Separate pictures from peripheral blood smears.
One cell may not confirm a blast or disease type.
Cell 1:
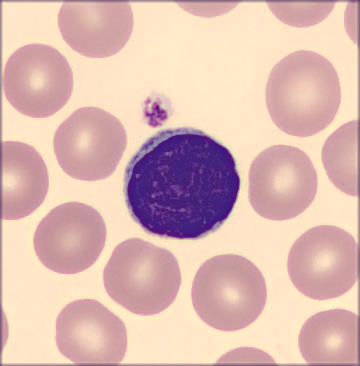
Lymphocyte.
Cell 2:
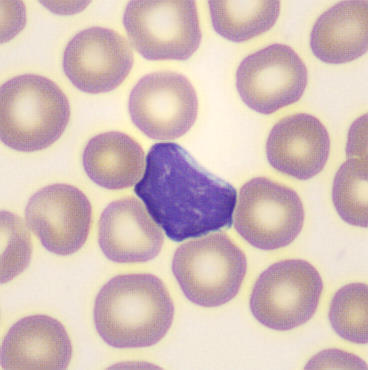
Chronic lymphocytic leukemia cell.
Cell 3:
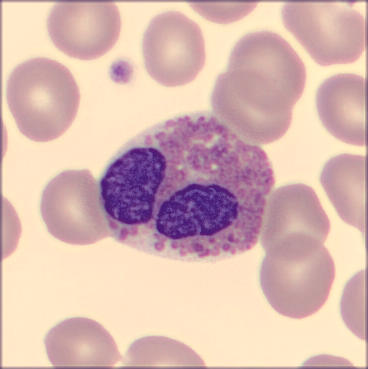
Eosinophil.
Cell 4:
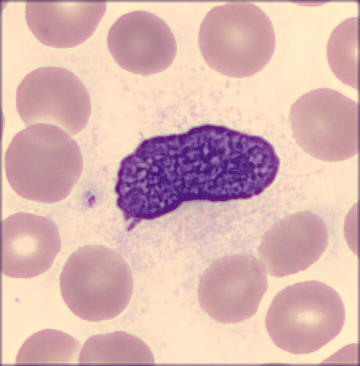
Lysed cell.
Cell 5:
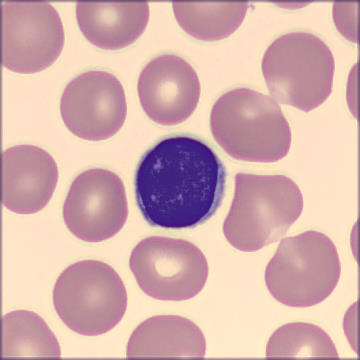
Chronic lymphocytic leukemia cell.
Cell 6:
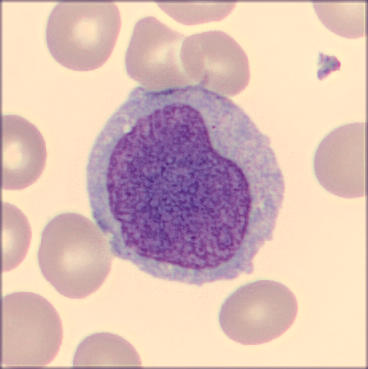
Monoblast.